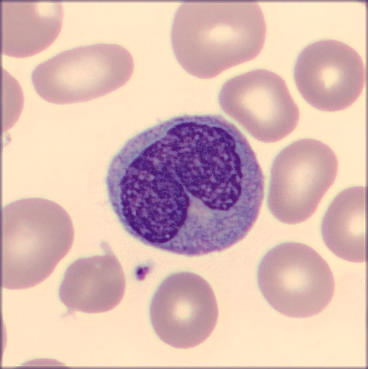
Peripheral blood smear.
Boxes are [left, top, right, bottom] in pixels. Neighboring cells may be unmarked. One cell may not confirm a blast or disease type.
Monocyte: [104, 112, 266, 259]